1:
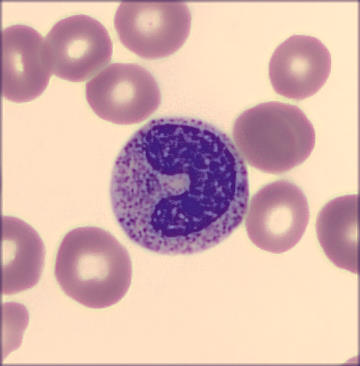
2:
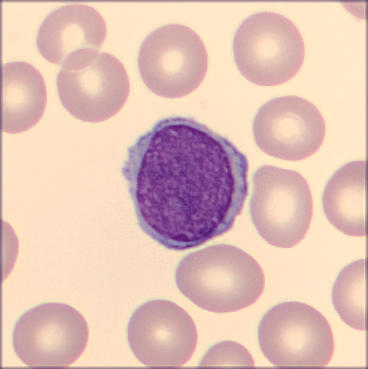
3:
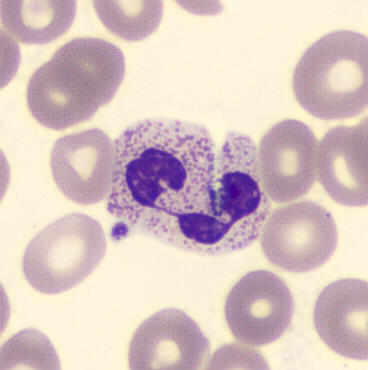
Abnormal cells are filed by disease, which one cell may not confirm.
Cells from blood smears; they may come from different patients.
1: neutrophil
2: marginal zone lymphoma cell
3: neutrophil